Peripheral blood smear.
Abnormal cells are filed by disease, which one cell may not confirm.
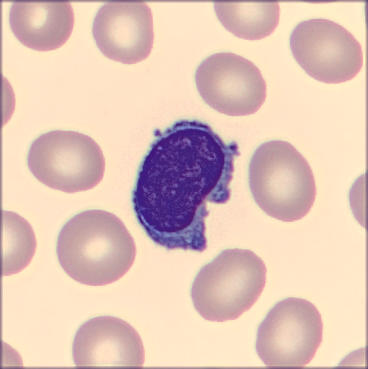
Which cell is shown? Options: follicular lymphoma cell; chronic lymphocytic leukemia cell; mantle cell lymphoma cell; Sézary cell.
This is a chronic lymphocytic leukemia cell.